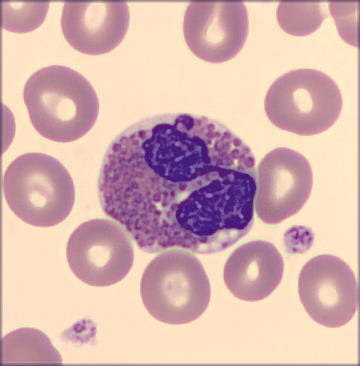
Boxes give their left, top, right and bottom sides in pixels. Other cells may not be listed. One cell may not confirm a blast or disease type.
Stained blood film.
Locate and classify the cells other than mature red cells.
Eosinophil: left=96, top=108, right=257, bottom=257